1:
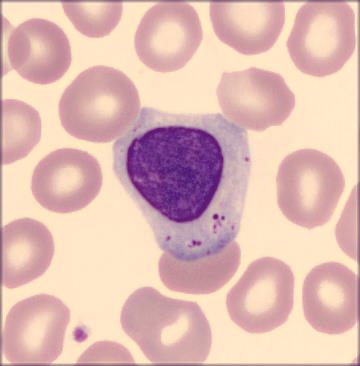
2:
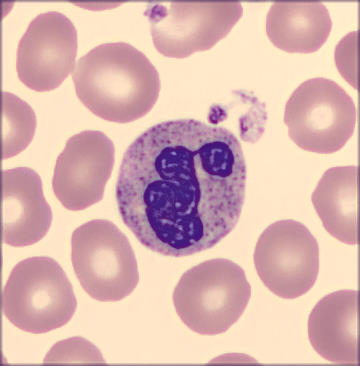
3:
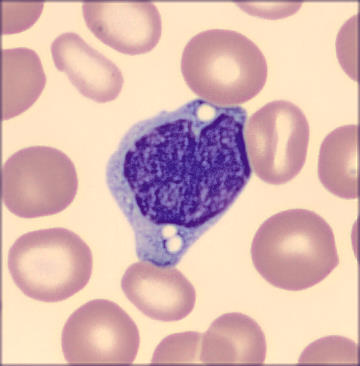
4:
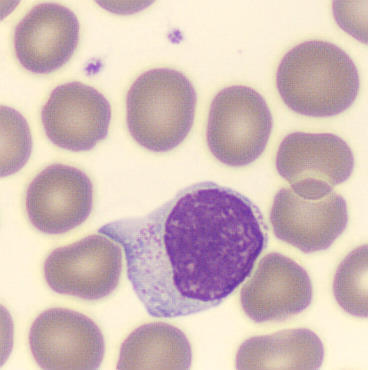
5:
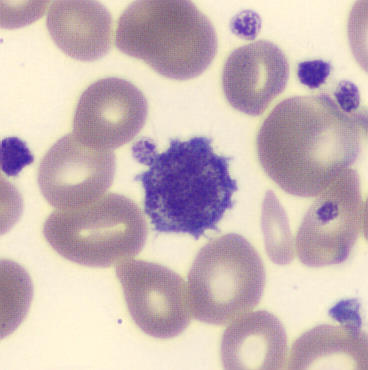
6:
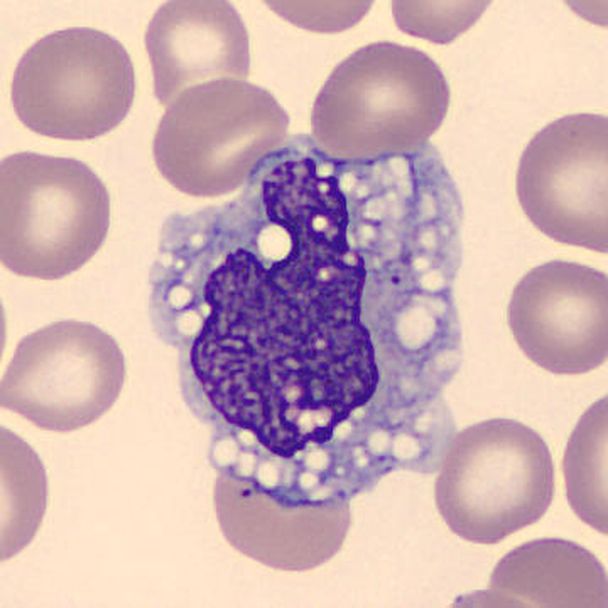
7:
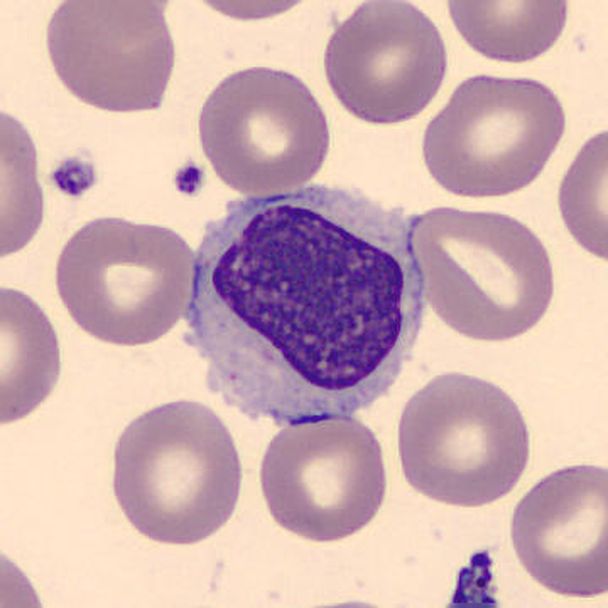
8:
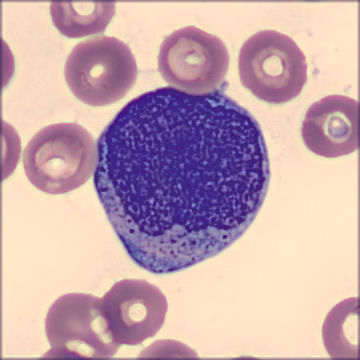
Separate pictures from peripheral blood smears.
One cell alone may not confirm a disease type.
1: large granular lymphocyte
2: neutrophil
3: follicular lymphoma cell
4: large granular lymphocyte
5: giant platelet
6: monocyte
7: marginal zone lymphoma cell
8: acute promyelocytic leukemia (AML-M3) cell